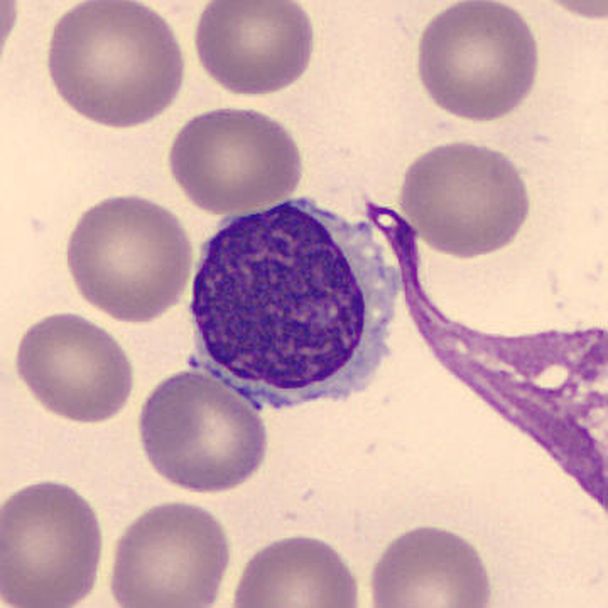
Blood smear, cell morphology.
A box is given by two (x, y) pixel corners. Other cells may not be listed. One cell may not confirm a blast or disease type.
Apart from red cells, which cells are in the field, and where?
Marginal zone lymphoma cell: (187, 193)-(399, 411)